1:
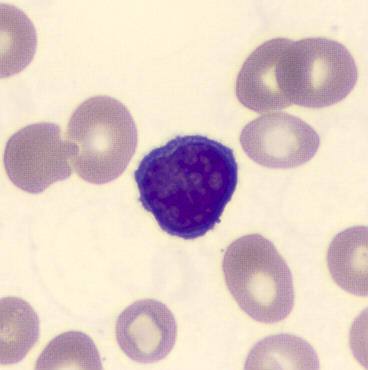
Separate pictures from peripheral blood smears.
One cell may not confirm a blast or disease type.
Lymphocyte.
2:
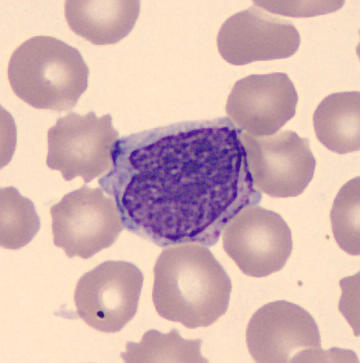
Myelocyte.
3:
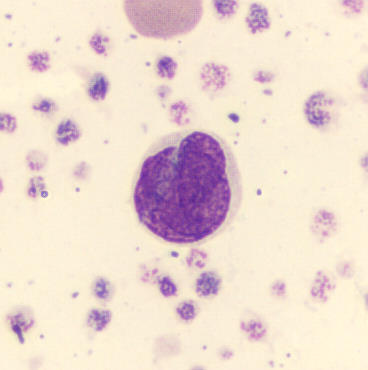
Sézary cell.
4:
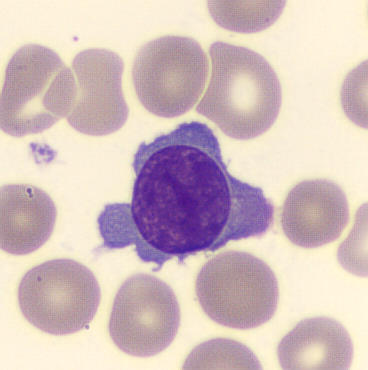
Lymphocyte.
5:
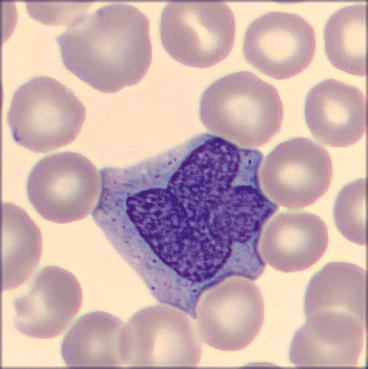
Monocyte.
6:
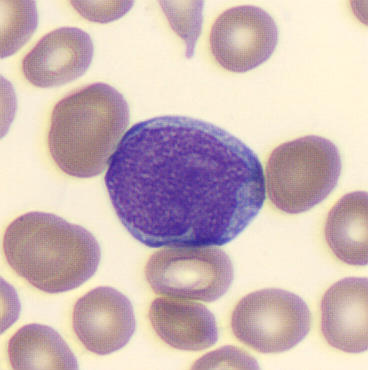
Myeloblast.